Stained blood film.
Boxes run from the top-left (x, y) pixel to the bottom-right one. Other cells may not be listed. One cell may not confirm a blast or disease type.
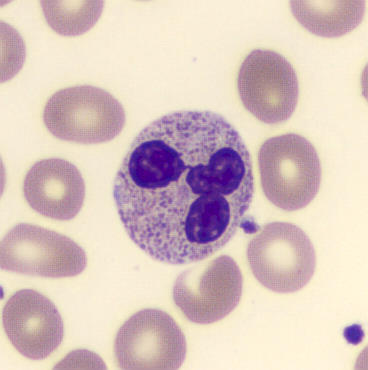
Neutrophil: (111, 108) to (258, 266)